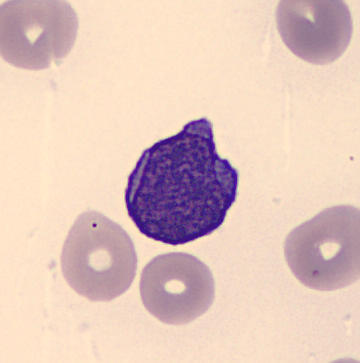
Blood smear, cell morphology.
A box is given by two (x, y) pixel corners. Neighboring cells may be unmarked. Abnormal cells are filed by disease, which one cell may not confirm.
Acute promyelocytic leukemia (AML-M3) cell: (123, 117)-(239, 246)